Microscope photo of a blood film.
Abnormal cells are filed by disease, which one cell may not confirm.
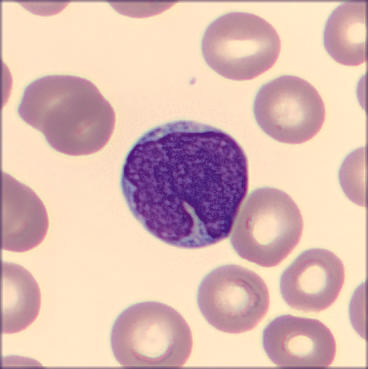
This is a lymphoblast.